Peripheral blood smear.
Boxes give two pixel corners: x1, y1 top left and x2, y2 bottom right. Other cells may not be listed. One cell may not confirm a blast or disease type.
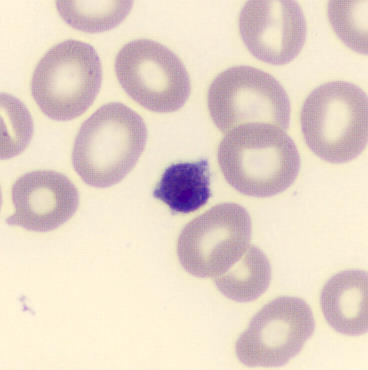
x1=151 y1=158 x2=211 y2=214: giant platelet